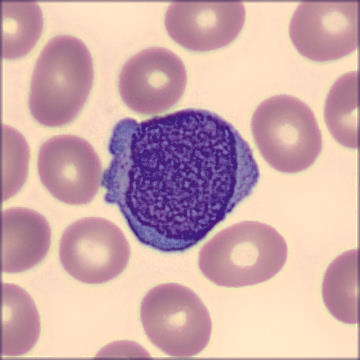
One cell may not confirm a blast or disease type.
Microscope photo of a blood film.
This is an acute promyelocytic leukemia (AML-M3) cell.